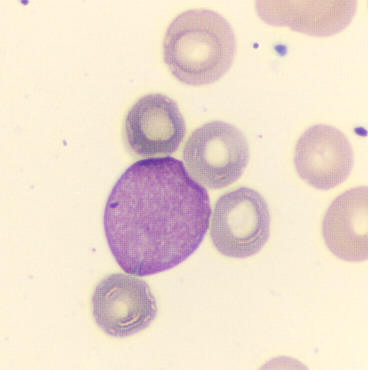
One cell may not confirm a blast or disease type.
Peripheral blood smear.
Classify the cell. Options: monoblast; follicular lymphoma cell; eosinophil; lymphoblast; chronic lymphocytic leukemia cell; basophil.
This is a lymphoblast.